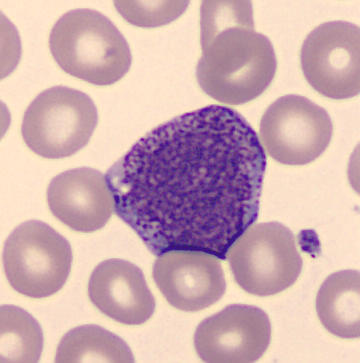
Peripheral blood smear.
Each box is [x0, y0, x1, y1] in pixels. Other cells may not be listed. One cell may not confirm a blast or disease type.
[105, 104, 266, 262]: promyelocyte